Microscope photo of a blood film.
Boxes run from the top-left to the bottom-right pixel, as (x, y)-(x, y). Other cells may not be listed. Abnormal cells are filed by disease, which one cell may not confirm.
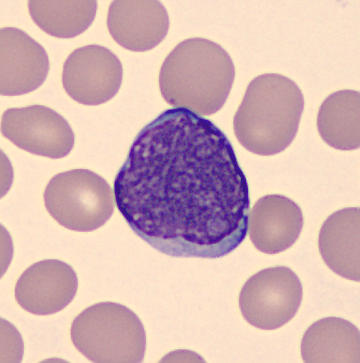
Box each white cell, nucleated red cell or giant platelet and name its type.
Lymphoblast: (111, 105)-(251, 260)